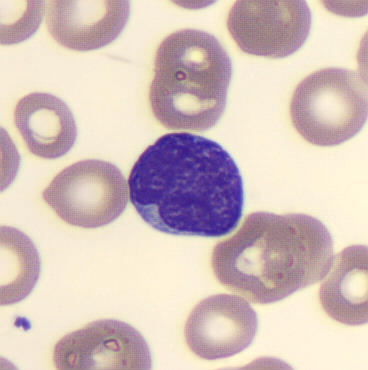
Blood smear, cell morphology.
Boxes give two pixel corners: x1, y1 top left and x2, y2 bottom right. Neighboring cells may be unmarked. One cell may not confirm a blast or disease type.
Lymphoblast: x1=125 y1=128 x2=247 y2=241